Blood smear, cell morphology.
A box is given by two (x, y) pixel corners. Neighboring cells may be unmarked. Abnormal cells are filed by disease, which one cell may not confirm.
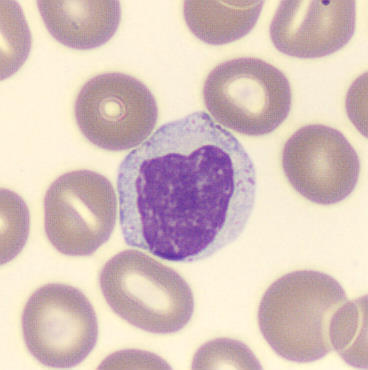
(114, 110)-(259, 267): large granular lymphocyte